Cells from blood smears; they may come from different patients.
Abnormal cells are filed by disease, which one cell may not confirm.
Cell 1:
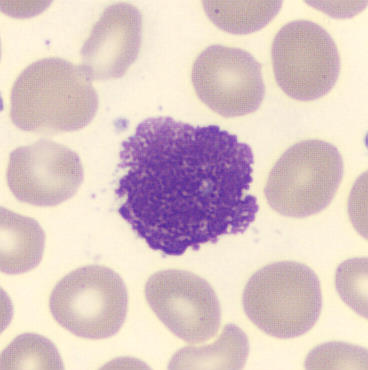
Lysed cell.
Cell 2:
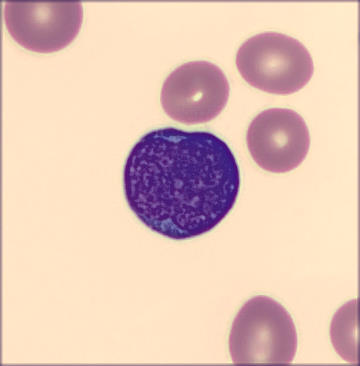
Lymphoblast.